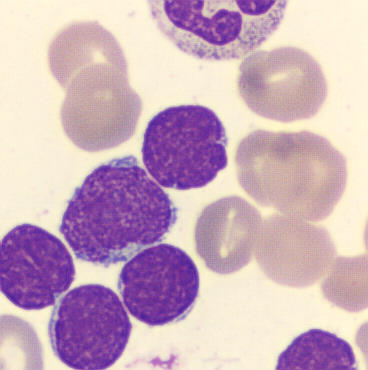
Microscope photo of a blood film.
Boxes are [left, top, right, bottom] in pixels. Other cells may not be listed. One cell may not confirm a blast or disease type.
[1, 222, 74, 310]: follicular lymphoma cell
[47, 281, 134, 368]: follicular lymphoma cell
[59, 154, 176, 267]: follicular lymphoma cell
[118, 244, 200, 326]: follicular lymphoma cell
[141, 100, 229, 191]: follicular lymphoma cell
5 cells are marked: follicular lymphoma cell (5).